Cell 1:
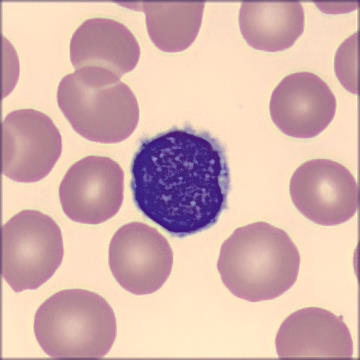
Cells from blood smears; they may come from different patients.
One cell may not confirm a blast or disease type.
Chronic lymphocytic leukemia cell.
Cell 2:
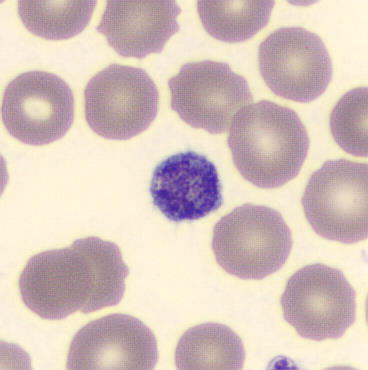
Giant platelet.
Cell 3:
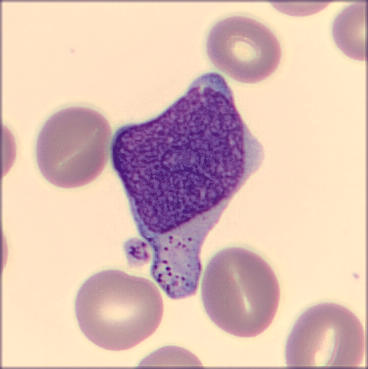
Myeloblast.
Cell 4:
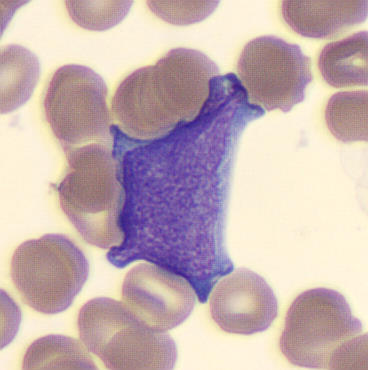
Myeloblast.
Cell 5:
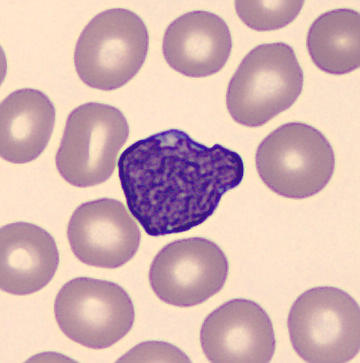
Lymphoblast.
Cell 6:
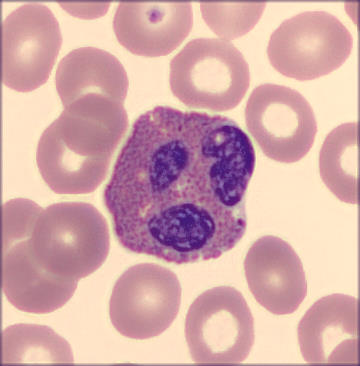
Eosinophil.
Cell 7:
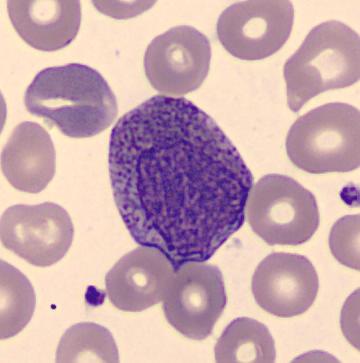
Promyelocyte.
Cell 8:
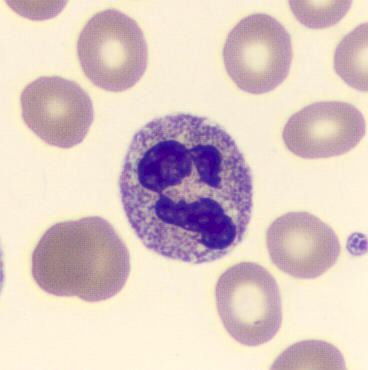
Neutrophil.